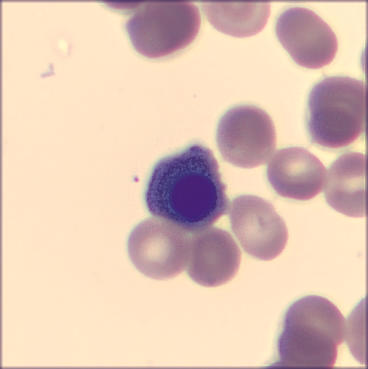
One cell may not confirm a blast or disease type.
Stained blood film.
Erythroblast.